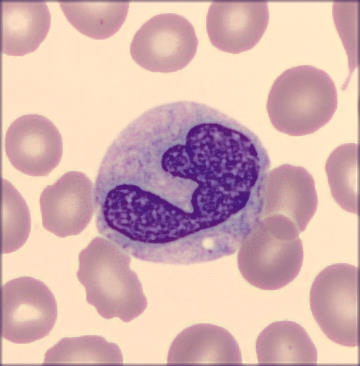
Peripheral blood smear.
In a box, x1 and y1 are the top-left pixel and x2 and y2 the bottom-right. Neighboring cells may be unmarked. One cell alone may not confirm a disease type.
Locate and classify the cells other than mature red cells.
Monocyte: x1=91 y1=99 x2=270 y2=268